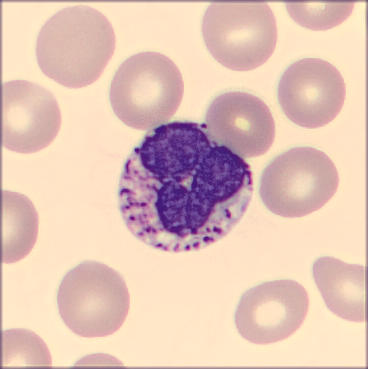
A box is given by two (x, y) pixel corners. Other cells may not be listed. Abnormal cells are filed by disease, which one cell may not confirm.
Microscope photo of a blood film.
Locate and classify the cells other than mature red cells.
Basophil: (115, 119)-(254, 256)